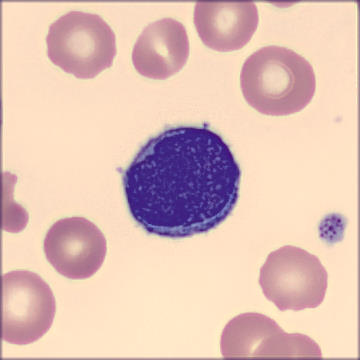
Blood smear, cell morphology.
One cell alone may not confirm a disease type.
The cell is an acute promyelocytic leukemia (AML-M3) cell.